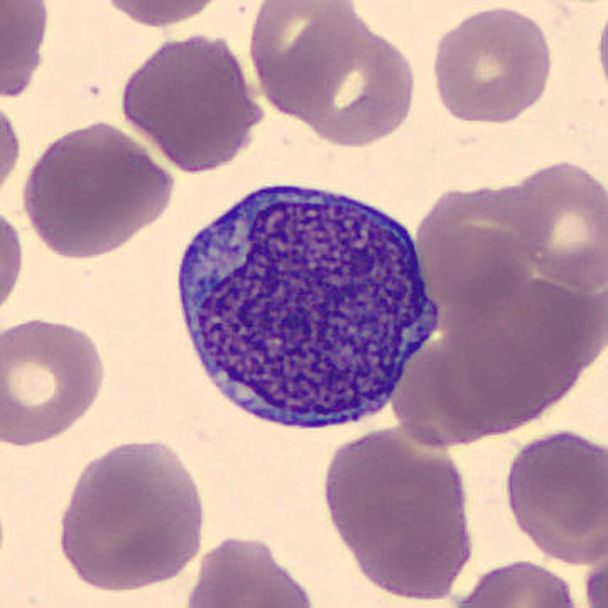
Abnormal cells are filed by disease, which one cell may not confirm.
Microscope photo of a blood film.
Myeloblast.